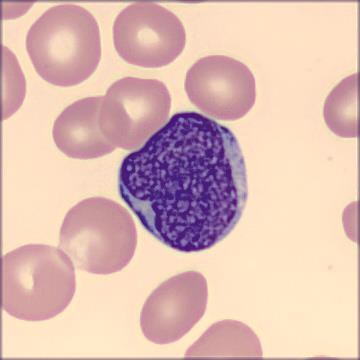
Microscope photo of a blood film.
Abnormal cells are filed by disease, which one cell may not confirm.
Undifferentiated blast.